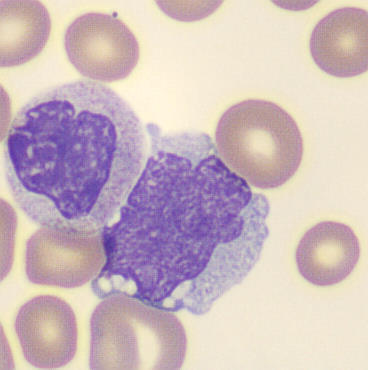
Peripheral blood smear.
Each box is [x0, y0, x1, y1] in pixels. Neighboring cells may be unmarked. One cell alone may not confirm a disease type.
[2, 79, 149, 236]: neutrophil
[92, 127, 270, 317]: monocyte